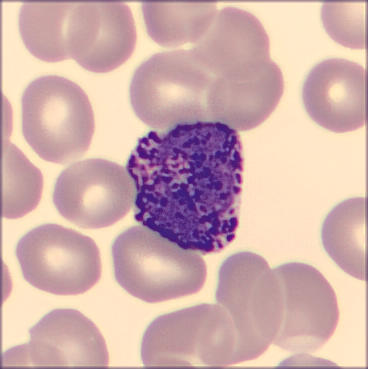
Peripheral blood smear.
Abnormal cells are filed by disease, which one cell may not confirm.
The cell is a basophil.